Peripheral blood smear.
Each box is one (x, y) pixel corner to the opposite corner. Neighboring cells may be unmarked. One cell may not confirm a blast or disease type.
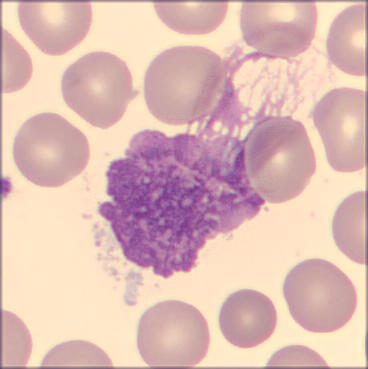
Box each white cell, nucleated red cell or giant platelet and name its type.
Lysed cell: (94, 127) to (263, 287)